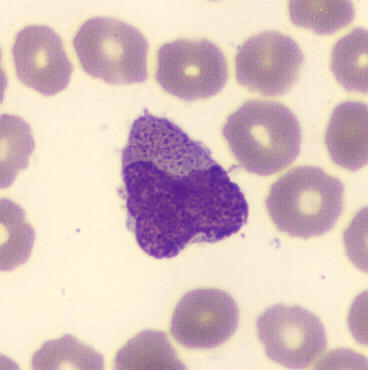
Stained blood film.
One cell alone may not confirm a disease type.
Classified as an acute promyelocytic leukemia (AML-M3) cell.